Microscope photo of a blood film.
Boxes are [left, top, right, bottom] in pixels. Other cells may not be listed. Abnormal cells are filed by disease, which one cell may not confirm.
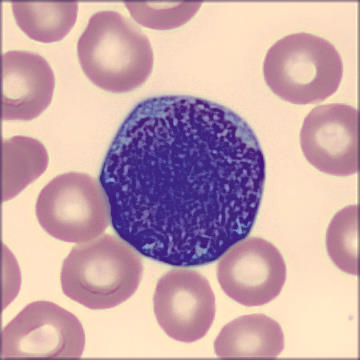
[95, 92, 269, 269]: undifferentiated blast